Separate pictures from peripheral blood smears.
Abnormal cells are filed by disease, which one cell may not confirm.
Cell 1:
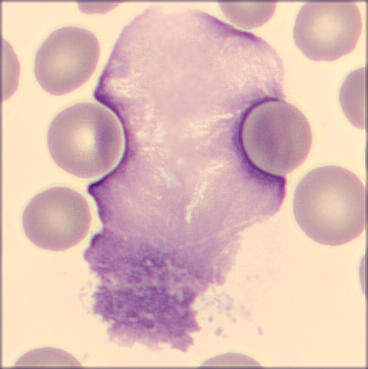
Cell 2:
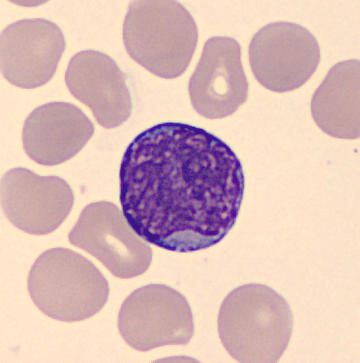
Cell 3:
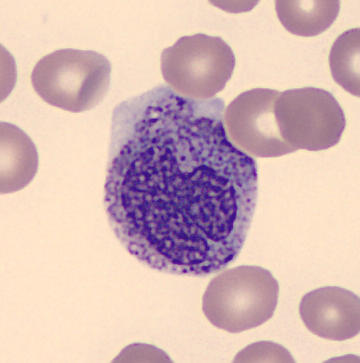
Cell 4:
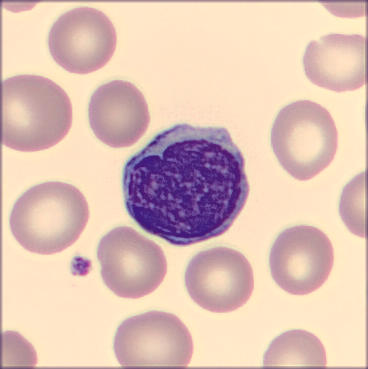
Cell 1: lysed cell
Cell 2: lymphoblast
Cell 3: metamyelocyte
Cell 4: chronic lymphocytic leukemia cell